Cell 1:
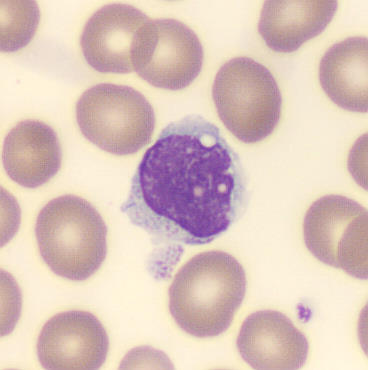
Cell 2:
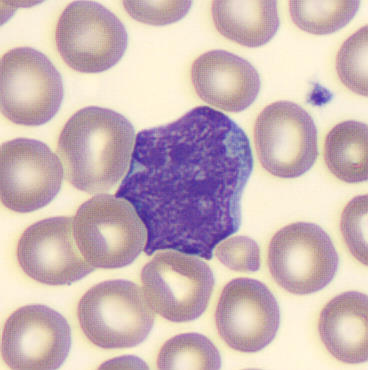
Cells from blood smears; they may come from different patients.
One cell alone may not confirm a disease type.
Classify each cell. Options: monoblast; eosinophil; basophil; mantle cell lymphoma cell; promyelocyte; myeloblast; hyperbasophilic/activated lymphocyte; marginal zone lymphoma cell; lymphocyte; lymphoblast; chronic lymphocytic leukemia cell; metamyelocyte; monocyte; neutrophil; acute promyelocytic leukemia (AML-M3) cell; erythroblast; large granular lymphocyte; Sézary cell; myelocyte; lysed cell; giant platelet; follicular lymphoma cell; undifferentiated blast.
Cell 1: large granular lymphocyte
Cell 2: lymphoblast